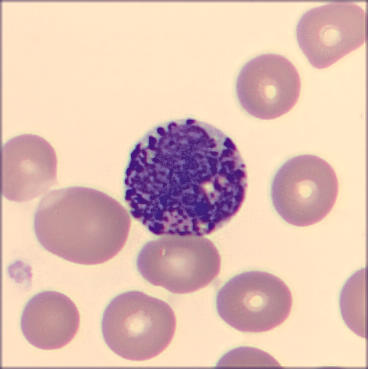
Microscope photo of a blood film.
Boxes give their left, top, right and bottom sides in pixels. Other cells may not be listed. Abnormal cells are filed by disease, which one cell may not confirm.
Basophil: left=122, top=116, right=247, bottom=239